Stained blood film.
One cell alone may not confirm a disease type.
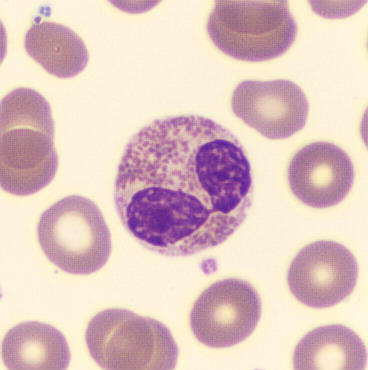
Eosinophil.